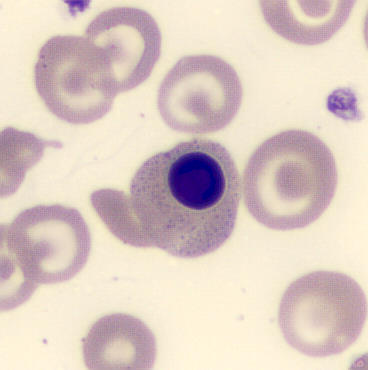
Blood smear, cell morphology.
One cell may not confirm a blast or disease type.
This is an erythroblast.